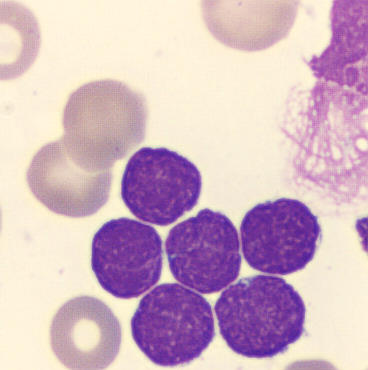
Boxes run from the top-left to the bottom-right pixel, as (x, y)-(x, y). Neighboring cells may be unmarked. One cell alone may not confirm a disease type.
Microscope photo of a blood film.
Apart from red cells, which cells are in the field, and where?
7 cells are marked: follicular lymphoma cell (6) and lysed cell (1).
Follicular lymphoma cell: (76, 205)-(161, 290)
Follicular lymphoma cell: (119, 144)-(203, 224)
Follicular lymphoma cell: (129, 277)-(216, 361)
Follicular lymphoma cell: (168, 198)-(229, 290)
Follicular lymphoma cell: (214, 273)-(308, 359)
Follicular lymphoma cell: (238, 195)-(324, 275)
Lysed cell: (273, 2)-(368, 181)